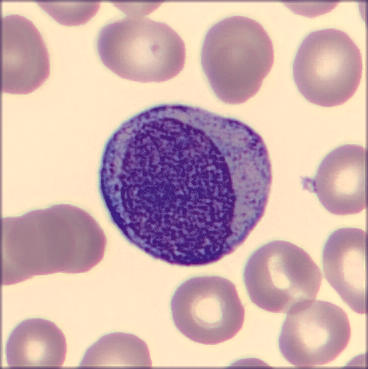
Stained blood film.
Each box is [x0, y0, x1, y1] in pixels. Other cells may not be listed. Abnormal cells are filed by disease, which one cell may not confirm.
Myeloblast: [95, 100, 274, 268]